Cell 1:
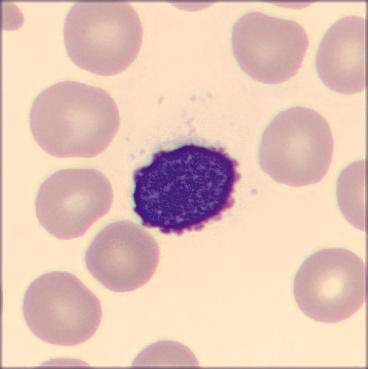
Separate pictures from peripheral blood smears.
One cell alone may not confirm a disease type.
Chronic lymphocytic leukemia cell.
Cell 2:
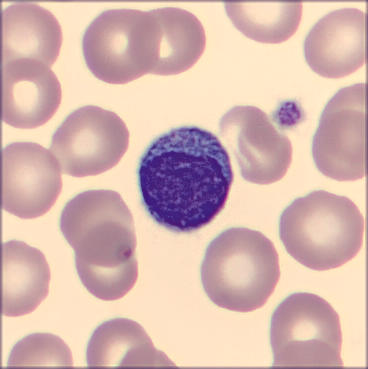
Lymphocyte.
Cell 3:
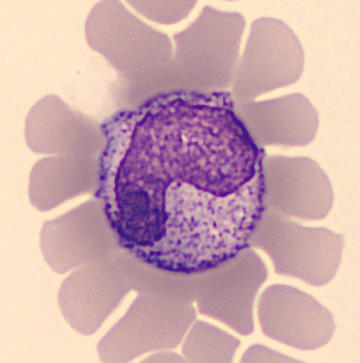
Metamyelocyte.
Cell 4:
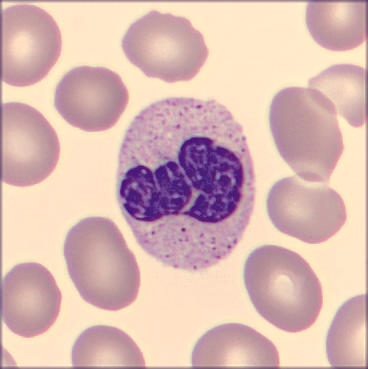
Neutrophil.